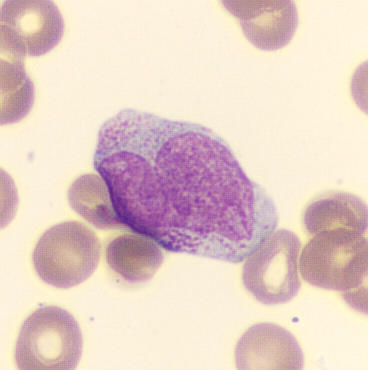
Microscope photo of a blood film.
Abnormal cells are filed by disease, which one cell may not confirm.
The cell is an acute promyelocytic leukemia (AML-M3) cell.